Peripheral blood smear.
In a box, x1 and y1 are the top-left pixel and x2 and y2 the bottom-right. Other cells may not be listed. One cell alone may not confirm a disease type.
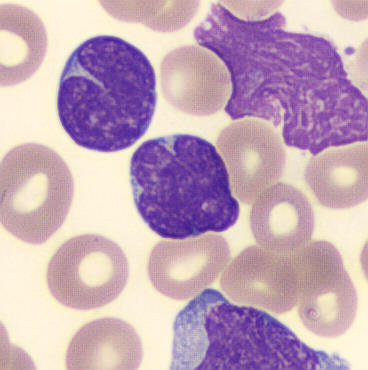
Mantle cell lymphoma cell: x1=55 y1=32 x2=158 y2=156
Mantle cell lymphoma cell: x1=127 y1=131 x2=239 y2=240
Lysed cell: x1=192 y1=12 x2=368 y2=120
3 cells are marked: mantle cell lymphoma cell (2) and lysed cell (1).